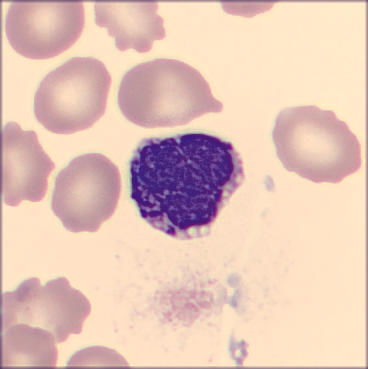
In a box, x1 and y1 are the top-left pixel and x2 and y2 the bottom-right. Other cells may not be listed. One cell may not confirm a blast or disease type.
Blood smear, cell morphology.
Basophil: x1=127 y1=130 x2=243 y2=240